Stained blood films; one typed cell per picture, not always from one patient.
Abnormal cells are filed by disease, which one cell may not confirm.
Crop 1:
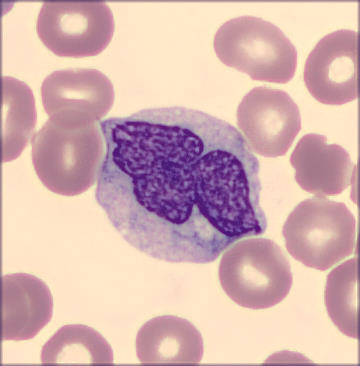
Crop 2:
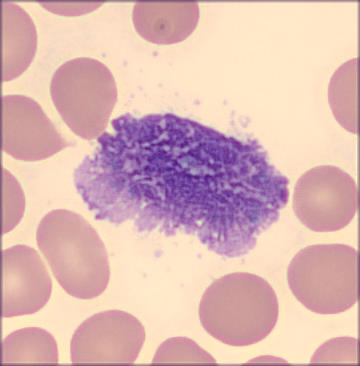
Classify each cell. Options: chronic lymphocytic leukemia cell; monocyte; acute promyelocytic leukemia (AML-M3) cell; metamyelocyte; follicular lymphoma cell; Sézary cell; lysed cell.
Crop 1: monocyte
Crop 2: lysed cell